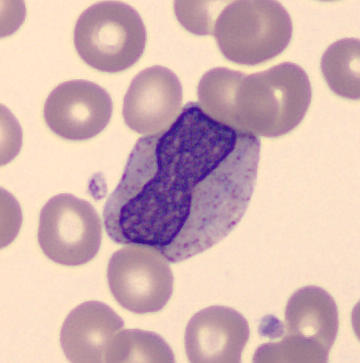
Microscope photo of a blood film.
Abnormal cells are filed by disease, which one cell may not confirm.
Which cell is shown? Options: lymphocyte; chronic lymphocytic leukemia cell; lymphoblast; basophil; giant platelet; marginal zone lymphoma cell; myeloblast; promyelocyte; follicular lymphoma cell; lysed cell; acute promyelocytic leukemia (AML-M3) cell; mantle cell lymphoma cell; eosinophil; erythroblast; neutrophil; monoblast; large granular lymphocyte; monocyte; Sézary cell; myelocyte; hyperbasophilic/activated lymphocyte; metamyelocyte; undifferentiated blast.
Metamyelocyte.